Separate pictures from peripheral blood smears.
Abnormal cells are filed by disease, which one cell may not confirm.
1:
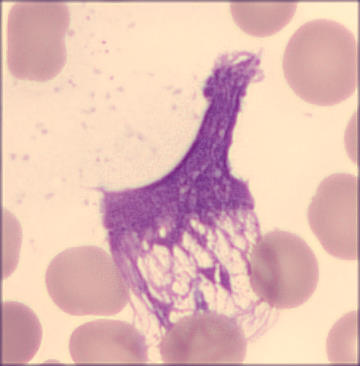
Lysed cell.
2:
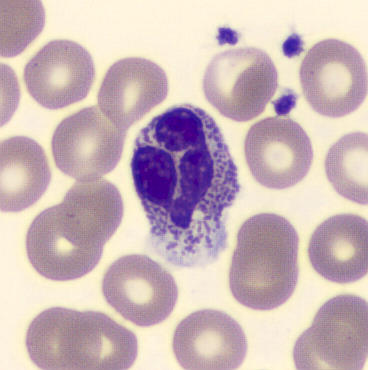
Neutrophil.
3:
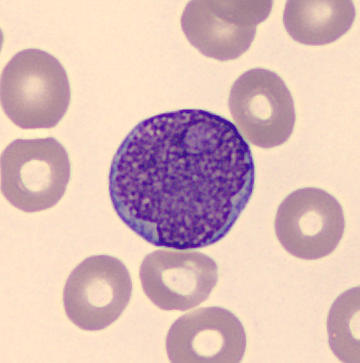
Myeloblast.